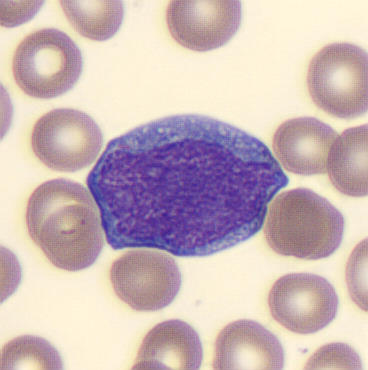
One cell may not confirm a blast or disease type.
Peripheral blood smear.
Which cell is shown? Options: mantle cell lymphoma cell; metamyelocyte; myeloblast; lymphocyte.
The cell is a myeloblast.